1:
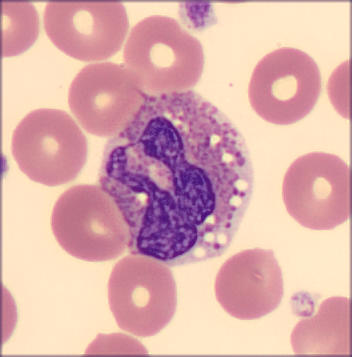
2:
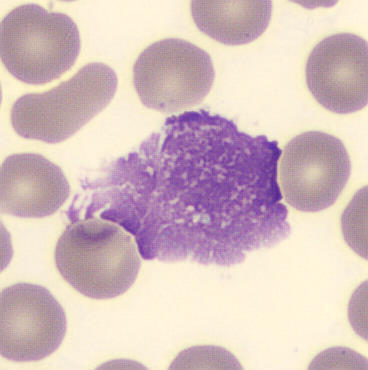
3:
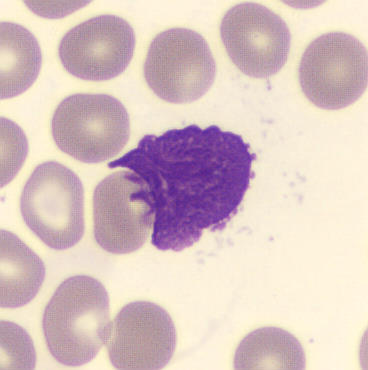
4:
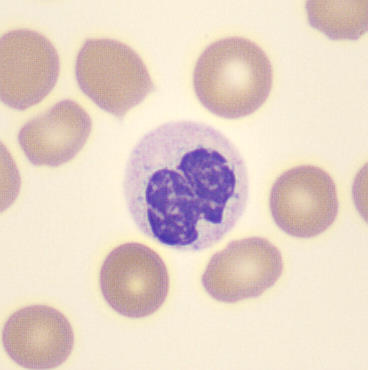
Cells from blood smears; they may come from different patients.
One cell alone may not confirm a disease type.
1: eosinophil
2: lysed cell
3: lysed cell
4: neutrophil